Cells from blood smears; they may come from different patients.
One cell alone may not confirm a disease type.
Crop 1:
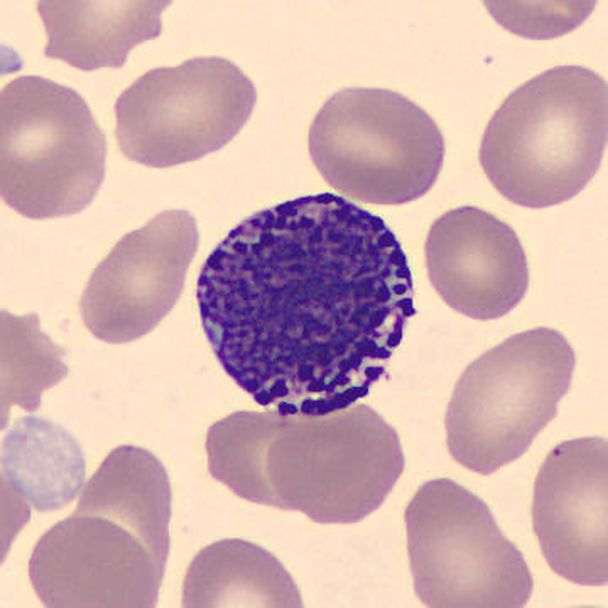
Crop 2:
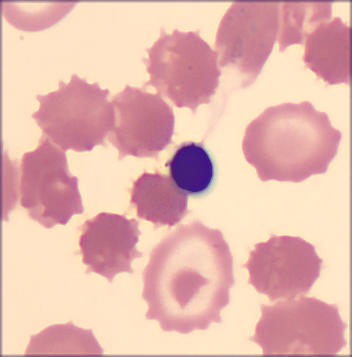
Crop 1: basophil
Crop 2: erythroblast